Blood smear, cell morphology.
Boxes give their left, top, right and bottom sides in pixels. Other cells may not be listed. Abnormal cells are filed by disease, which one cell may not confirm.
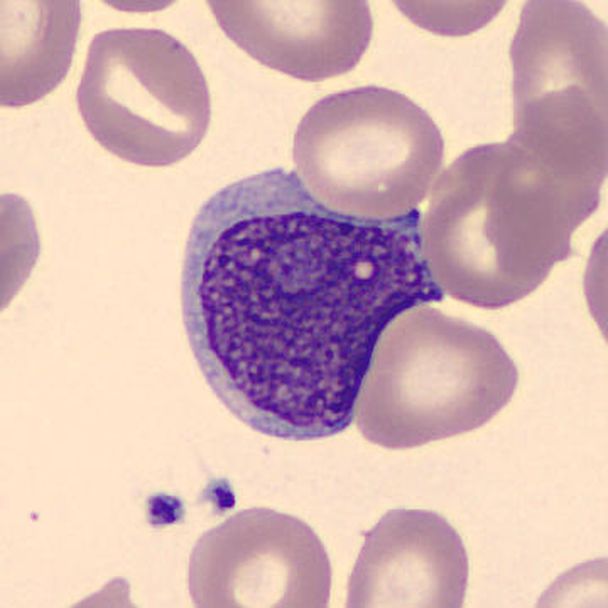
Myeloblast: left=178, top=169, right=440, bottom=442